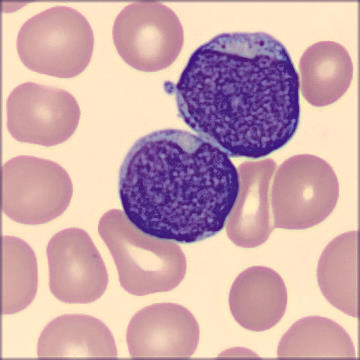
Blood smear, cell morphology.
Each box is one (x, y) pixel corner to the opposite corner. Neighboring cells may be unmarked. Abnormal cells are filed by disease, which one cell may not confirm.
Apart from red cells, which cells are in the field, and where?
Undifferentiated blast: (117, 126) to (239, 245)
Undifferentiated blast: (177, 31) to (301, 159)